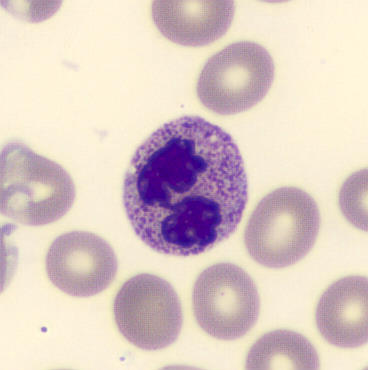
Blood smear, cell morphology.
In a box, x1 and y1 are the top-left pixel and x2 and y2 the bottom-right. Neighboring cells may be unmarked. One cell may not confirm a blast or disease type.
x1=121 y1=114 x2=253 y2=260: neutrophil